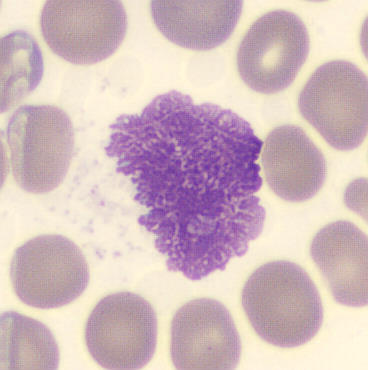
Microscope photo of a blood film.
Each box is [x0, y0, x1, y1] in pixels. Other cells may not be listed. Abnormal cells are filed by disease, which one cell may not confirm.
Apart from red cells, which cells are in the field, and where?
Lysed cell: [106, 90, 265, 283]